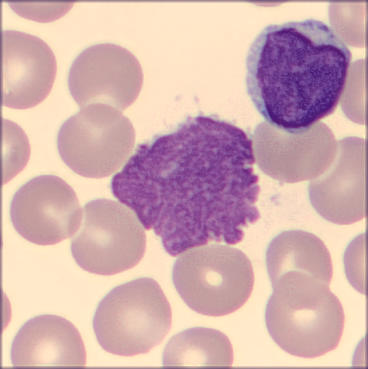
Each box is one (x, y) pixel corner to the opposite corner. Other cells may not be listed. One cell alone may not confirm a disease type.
Peripheral blood smear.
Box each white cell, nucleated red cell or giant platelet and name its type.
Lysed cell: (111, 114) to (261, 258)
Marginal zone lymphoma cell: (243, 17) to (345, 121)